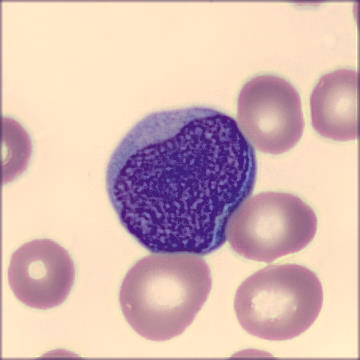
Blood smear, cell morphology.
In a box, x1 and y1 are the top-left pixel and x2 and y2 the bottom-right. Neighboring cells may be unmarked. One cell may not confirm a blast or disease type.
Undifferentiated blast: x1=105 y1=105 x2=258 y2=256